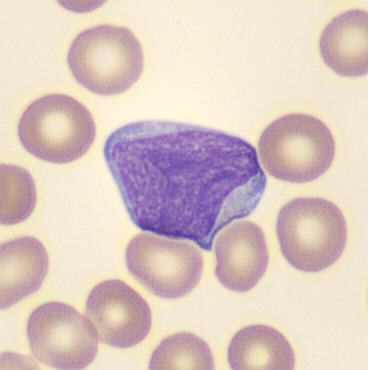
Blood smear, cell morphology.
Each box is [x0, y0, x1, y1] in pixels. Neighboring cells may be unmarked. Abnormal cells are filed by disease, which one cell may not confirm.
Undifferentiated blast: [100, 110, 269, 252]